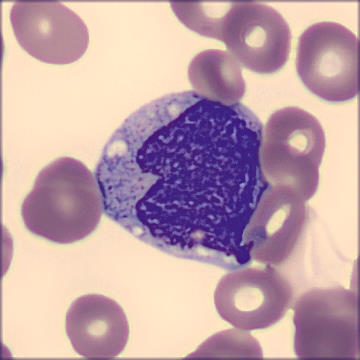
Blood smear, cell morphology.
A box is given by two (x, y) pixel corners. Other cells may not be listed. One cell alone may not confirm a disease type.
Acute promyelocytic leukemia (AML-M3) cell: (94, 87)-(270, 269)